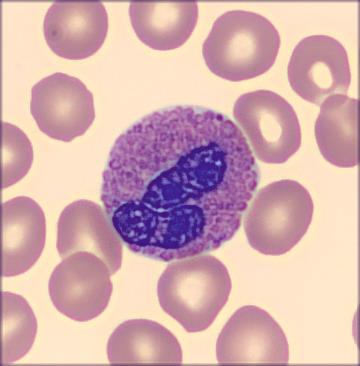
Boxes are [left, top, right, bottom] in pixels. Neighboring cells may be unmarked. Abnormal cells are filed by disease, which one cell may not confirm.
Peripheral blood smear.
Eosinophil: [97, 103, 257, 264]